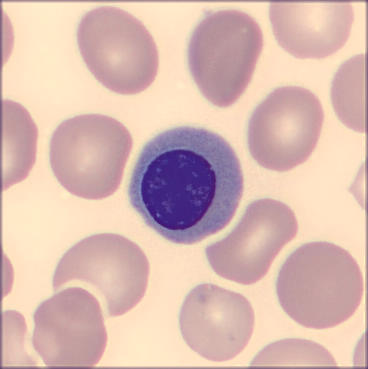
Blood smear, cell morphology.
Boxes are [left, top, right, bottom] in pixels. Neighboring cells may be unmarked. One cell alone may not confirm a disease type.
Erythroblast: [128, 123, 243, 244]